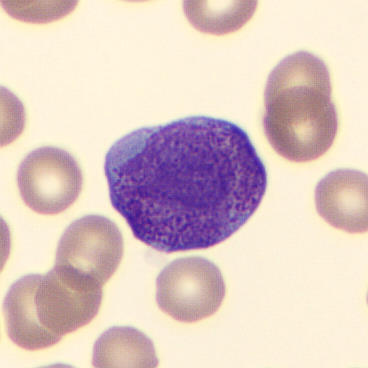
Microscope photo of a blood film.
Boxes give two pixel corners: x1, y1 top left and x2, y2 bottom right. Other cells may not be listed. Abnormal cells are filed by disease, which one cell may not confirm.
Acute promyelocytic leukemia (AML-M3) cell: x1=101 y1=111 x2=272 y2=258